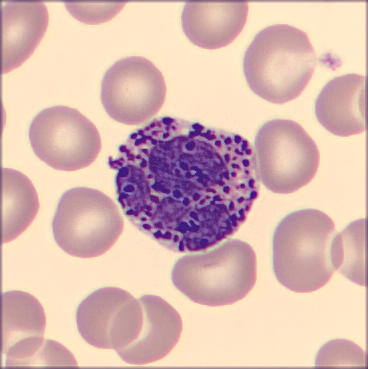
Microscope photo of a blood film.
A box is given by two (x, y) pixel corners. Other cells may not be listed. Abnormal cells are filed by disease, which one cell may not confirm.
Basophil: (108, 111)-(258, 256)